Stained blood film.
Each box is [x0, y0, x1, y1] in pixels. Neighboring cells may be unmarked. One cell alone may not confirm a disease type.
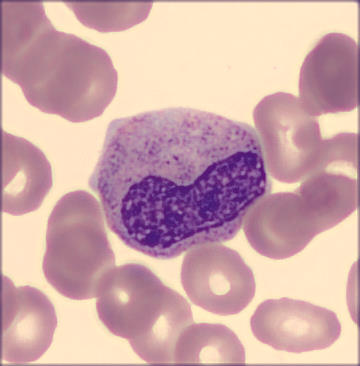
Metamyelocyte: [89, 103, 266, 260]